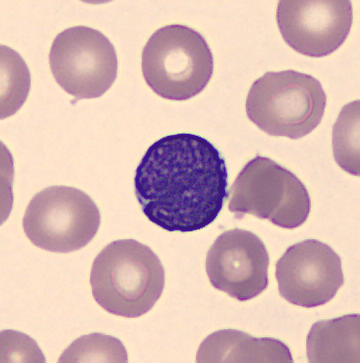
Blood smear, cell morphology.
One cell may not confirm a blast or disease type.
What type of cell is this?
The cell is a lymphoblast.